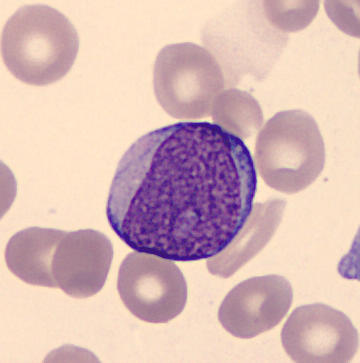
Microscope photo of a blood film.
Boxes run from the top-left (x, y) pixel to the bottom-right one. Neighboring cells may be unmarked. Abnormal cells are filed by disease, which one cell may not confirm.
Lymphoblast: (105, 118) to (263, 269)